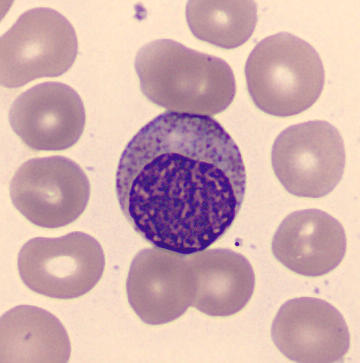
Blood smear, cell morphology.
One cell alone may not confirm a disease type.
Myelocyte.